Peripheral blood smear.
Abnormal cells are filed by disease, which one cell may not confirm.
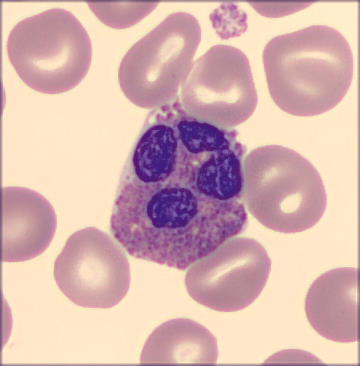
The cell is an eosinophil.